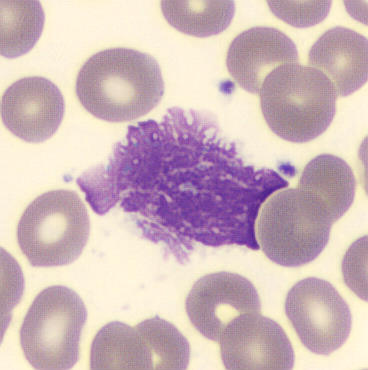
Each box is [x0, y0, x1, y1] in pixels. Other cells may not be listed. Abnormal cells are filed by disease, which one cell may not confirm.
Stained blood film.
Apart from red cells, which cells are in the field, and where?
Lysed cell: [95, 106, 291, 267]